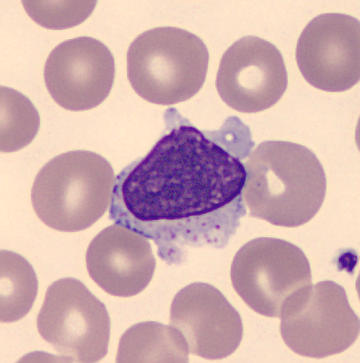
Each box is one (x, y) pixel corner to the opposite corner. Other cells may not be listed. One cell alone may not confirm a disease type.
Stained blood film.
(106, 110) to (251, 263): large granular lymphocyte